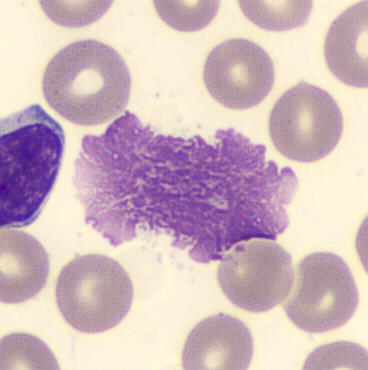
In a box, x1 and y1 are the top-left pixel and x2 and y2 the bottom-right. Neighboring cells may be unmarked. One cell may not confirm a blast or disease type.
Stained blood film.
x1=67 y1=108 x2=296 y2=267: lysed cell